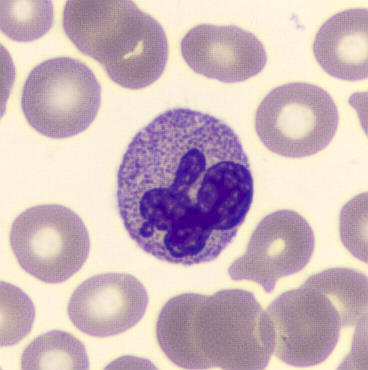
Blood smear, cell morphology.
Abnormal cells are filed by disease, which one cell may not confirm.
Neutrophil.